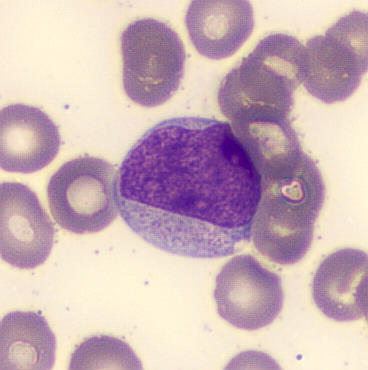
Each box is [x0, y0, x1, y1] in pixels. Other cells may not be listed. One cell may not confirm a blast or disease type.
Stained blood film.
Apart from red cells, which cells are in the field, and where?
Monoblast: [109, 114, 266, 261]